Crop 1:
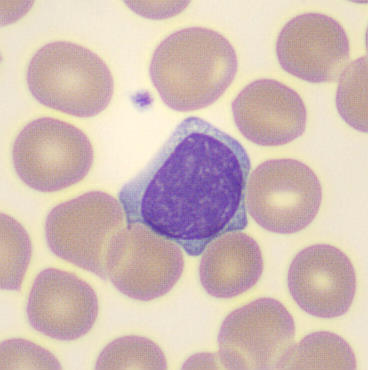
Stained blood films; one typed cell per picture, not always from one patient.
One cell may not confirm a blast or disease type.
Chronic lymphocytic leukemia cell.
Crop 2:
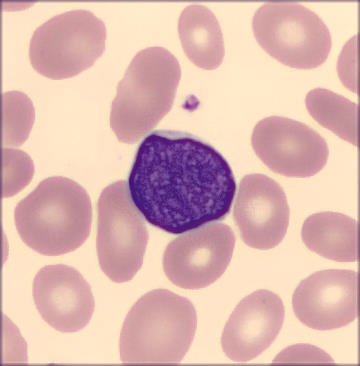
Lymphoblast.
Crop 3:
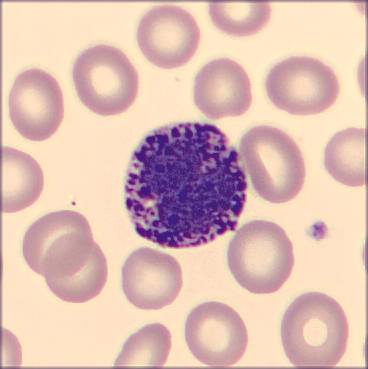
Basophil.